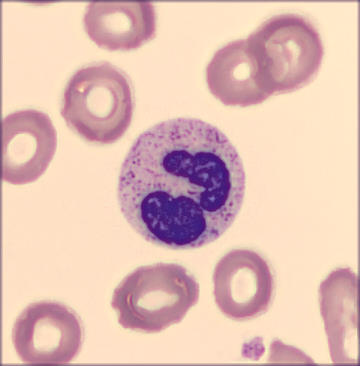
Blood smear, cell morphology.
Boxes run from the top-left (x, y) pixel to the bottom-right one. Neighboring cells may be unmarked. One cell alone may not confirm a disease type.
(116, 116) to (248, 251): neutrophil